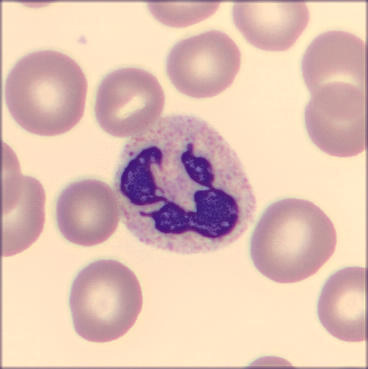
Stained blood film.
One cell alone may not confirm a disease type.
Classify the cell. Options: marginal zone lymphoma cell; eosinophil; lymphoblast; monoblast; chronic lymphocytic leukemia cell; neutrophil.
Neutrophil.